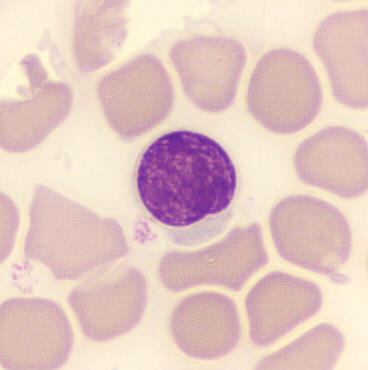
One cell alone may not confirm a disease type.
Blood smear, cell morphology.
Classified as a Sézary cell.